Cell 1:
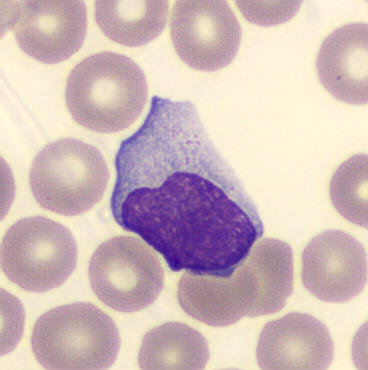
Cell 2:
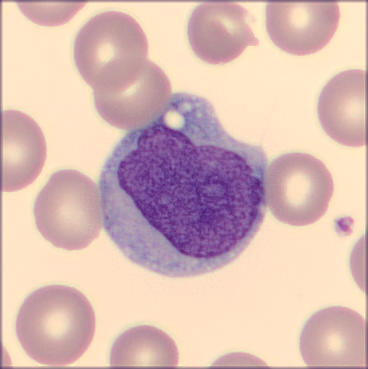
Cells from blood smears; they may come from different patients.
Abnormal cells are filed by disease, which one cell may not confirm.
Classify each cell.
Cell 1: hyperbasophilic/activated lymphocyte
Cell 2: monocyte